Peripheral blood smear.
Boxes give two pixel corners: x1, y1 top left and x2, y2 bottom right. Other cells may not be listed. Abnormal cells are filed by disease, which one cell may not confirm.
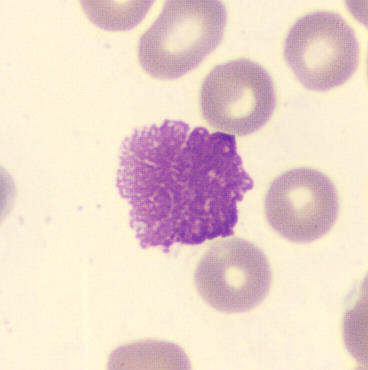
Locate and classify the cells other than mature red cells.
Lysed cell: x1=113 y1=117 x2=254 y2=257